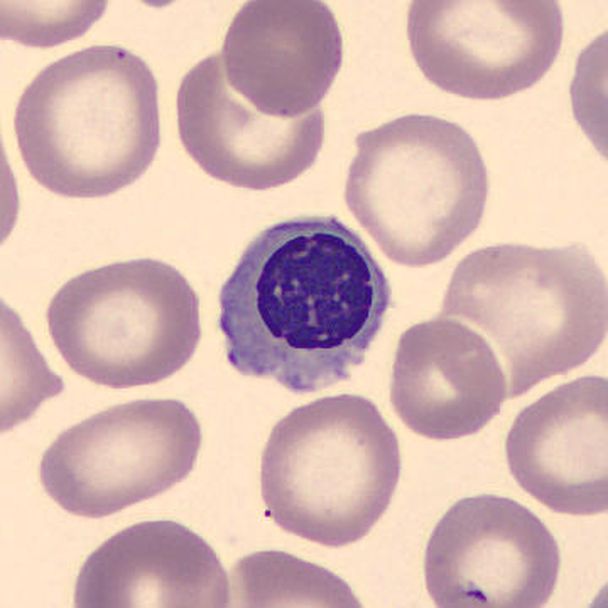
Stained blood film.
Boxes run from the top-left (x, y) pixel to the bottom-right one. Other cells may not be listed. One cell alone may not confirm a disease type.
(218, 211) to (391, 393): erythroblast